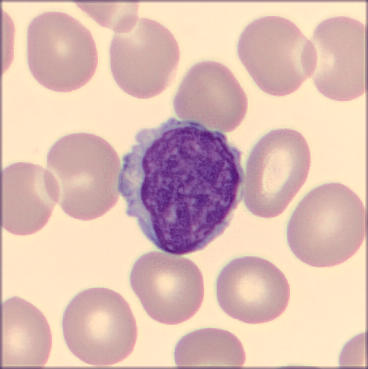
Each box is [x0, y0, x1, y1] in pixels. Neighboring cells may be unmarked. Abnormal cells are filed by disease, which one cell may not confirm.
Microscope photo of a blood film.
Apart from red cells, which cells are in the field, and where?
Chronic lymphocytic leukemia cell: [117, 116, 243, 256]